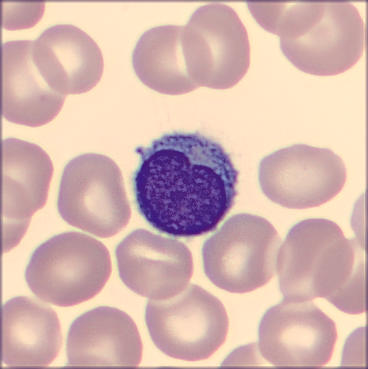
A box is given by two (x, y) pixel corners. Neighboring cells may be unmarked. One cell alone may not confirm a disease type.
Stained blood film.
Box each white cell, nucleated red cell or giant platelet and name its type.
Large granular lymphocyte: (131, 128)-(239, 239)